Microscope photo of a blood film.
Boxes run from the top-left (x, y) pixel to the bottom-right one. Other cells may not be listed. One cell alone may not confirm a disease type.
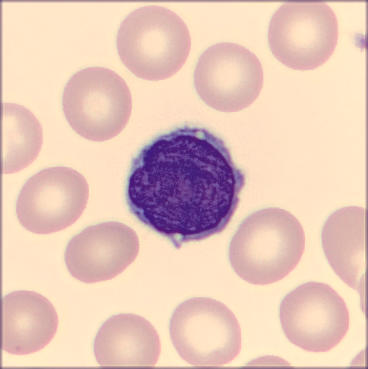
Sézary cell: (124, 123) to (245, 244)